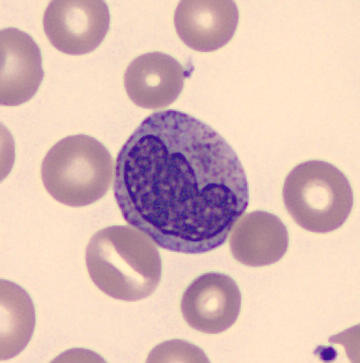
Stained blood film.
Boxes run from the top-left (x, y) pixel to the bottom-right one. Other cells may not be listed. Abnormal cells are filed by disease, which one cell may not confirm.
Metamyelocyte: (111, 106) to (250, 255)